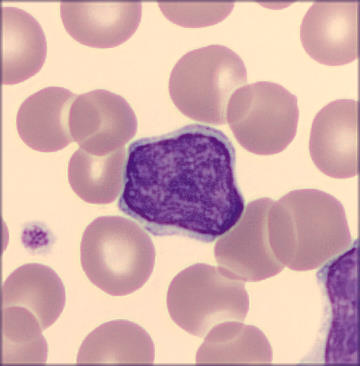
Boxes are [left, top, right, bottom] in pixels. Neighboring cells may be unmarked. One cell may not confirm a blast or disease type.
Blood smear, cell morphology.
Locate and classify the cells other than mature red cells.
Chronic lymphocytic leukemia cell: [119, 123, 244, 243]
Chronic lymphocytic leukemia cell: [314, 236, 359, 364]